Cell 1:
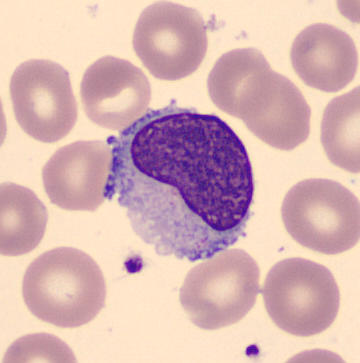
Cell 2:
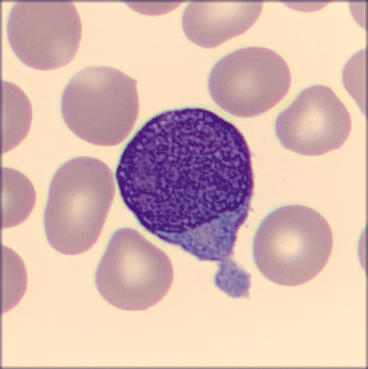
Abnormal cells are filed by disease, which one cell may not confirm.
Separate pictures from peripheral blood smears.
Cell 1: hyperbasophilic/activated lymphocyte
Cell 2: myeloblast